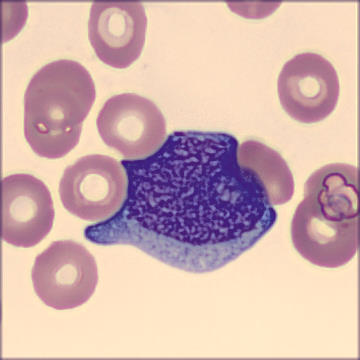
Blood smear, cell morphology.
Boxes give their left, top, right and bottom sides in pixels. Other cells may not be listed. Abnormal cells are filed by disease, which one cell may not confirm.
Undifferentiated blast: left=90, top=128, right=274, bottom=277